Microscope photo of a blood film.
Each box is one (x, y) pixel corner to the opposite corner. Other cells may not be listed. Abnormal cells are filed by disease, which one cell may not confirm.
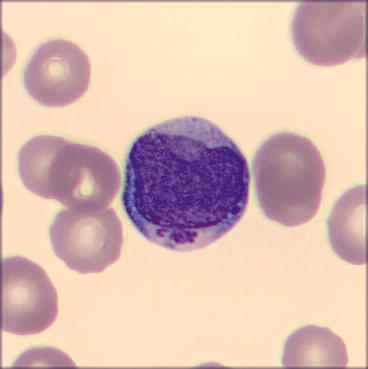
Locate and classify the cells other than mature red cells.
Myeloblast: (120, 115) to (251, 253)